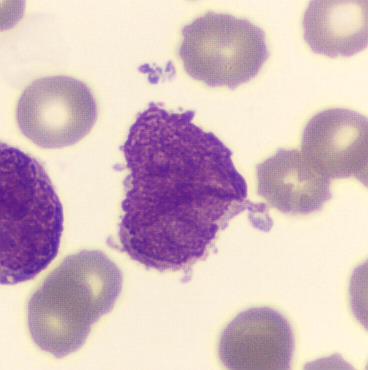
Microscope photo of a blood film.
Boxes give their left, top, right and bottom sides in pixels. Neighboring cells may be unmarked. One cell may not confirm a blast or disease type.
Acute promyelocytic leukemia (AML-M3) cell: left=111, top=102, right=249, bottom=277